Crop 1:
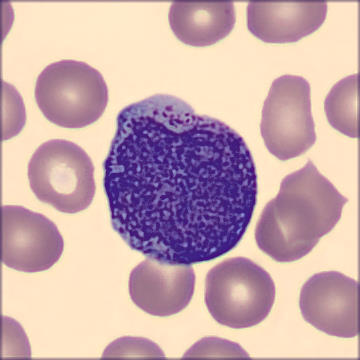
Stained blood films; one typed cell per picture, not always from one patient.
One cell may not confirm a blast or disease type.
Acute promyelocytic leukemia (AML-M3) cell.
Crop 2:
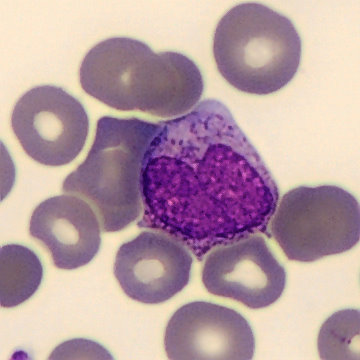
Monocyte.
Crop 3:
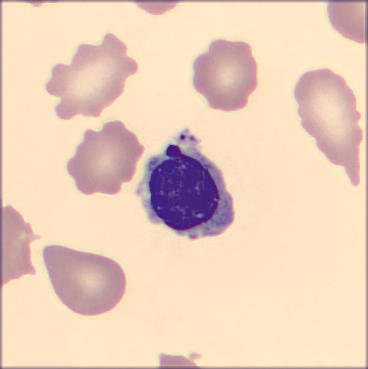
Erythroblast.